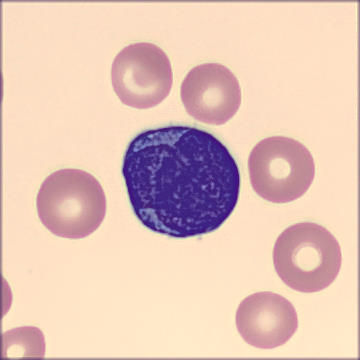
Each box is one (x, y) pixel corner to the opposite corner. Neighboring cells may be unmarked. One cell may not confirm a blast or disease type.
Microscope photo of a blood film.
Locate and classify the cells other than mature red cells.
Acute promyelocytic leukemia (AML-M3) cell: (121, 122) to (242, 240)